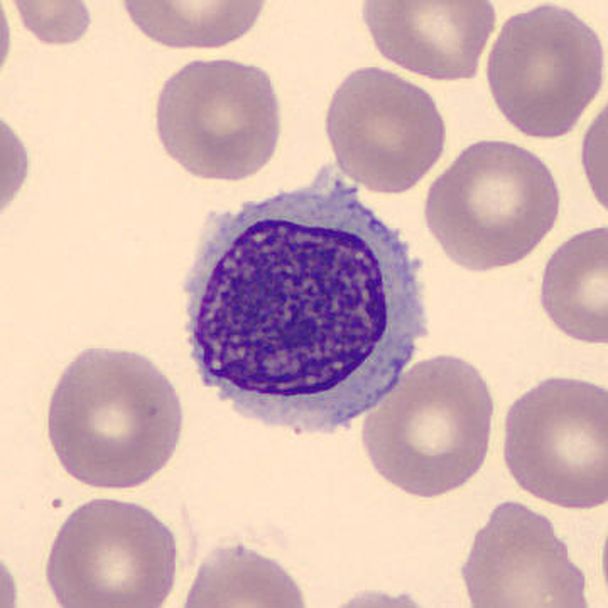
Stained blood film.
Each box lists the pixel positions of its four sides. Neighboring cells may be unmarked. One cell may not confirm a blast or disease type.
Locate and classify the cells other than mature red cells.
Marginal zone lymphoma cell: left=183, top=166, right=427, bottom=435